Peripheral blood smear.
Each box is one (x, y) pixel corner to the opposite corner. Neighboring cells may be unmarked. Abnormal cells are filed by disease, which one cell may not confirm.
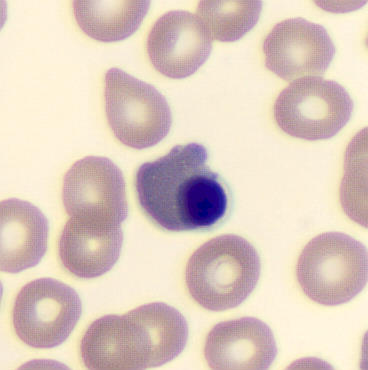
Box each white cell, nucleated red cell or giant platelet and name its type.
Erythroblast: (132, 140) to (231, 233)